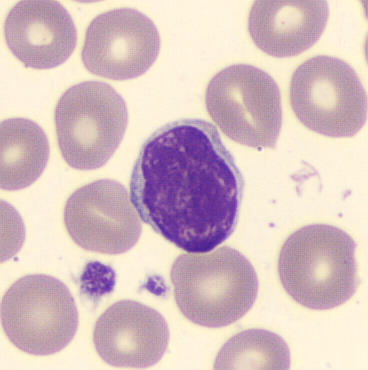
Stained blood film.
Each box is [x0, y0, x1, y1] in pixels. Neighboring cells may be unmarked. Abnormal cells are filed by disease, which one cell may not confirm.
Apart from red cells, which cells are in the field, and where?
Chronic lymphocytic leukemia cell: [129, 116, 245, 252]